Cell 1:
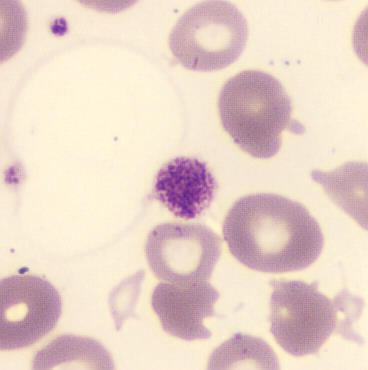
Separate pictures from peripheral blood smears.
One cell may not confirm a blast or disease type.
Giant platelet.
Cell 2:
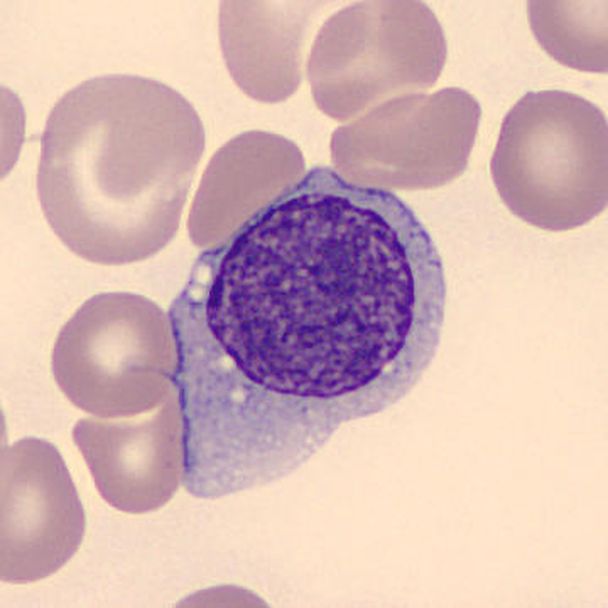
Myeloblast.